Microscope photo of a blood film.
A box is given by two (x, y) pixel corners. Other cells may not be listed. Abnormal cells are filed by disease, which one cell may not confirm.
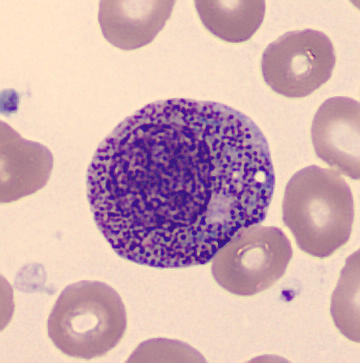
(83, 93)-(276, 271): promyelocyte